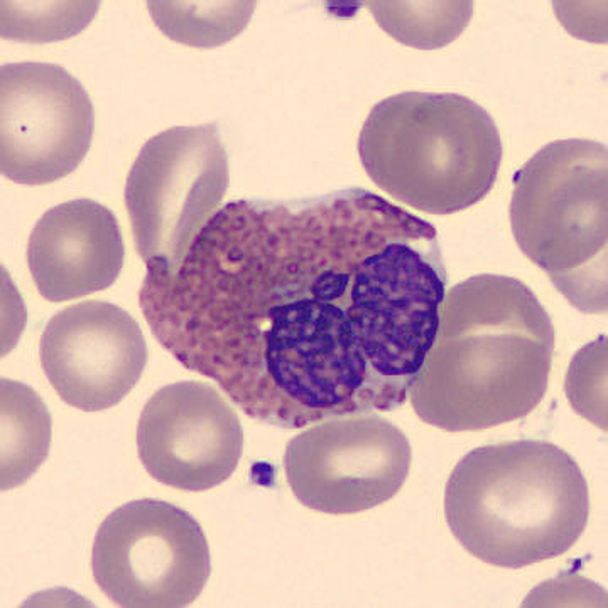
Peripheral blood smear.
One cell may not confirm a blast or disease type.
This is an eosinophil.